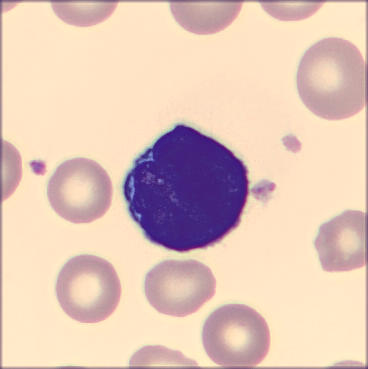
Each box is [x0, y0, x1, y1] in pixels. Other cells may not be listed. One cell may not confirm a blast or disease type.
Peripheral blood smear.
[120, 121, 249, 252]: Sézary cell